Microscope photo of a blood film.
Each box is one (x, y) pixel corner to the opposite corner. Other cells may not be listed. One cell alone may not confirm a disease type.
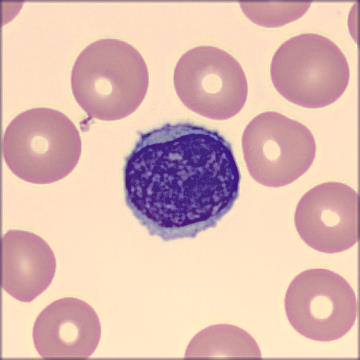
(122, 119) to (242, 242): chronic lymphocytic leukemia cell